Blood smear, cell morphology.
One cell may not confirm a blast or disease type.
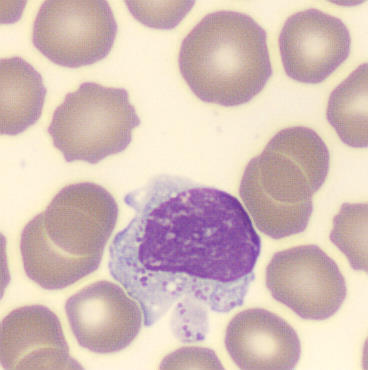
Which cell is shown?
The cell is a large granular lymphocyte.